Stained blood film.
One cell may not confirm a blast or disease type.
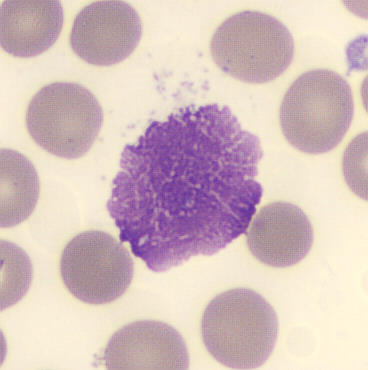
The cell is a lysed cell.